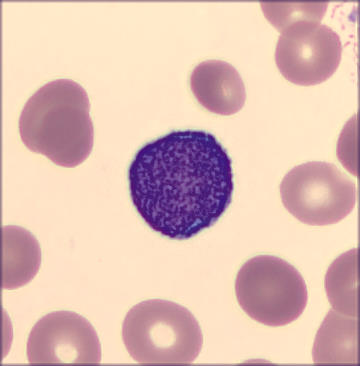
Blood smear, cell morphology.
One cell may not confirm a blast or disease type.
Cell type: lymphoblast.